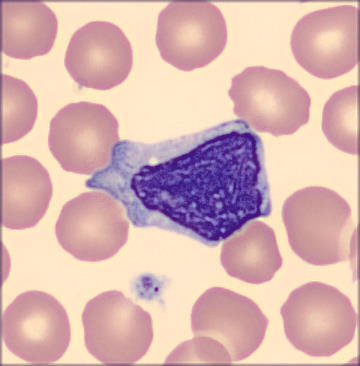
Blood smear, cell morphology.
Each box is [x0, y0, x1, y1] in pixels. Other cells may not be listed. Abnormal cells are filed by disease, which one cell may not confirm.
[95, 117, 274, 247]: marginal zone lymphoma cell